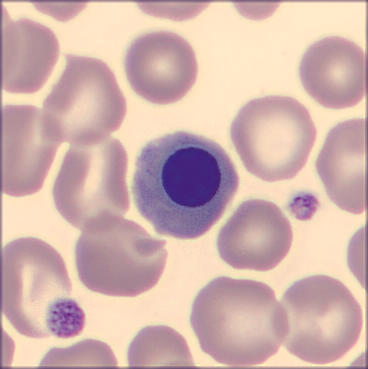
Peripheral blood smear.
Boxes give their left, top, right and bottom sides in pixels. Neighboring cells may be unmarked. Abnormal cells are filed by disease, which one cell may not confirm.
left=131, top=128, right=237, bottom=238: erythroblast